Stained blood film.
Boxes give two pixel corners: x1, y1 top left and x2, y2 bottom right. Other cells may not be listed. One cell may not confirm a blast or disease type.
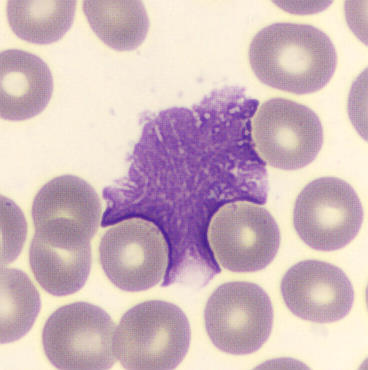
Lysed cell: x1=102 y1=88 x2=268 y2=289